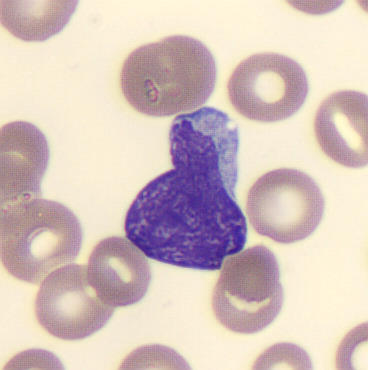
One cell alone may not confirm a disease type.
Peripheral blood smear.
This is a lymphoblast.